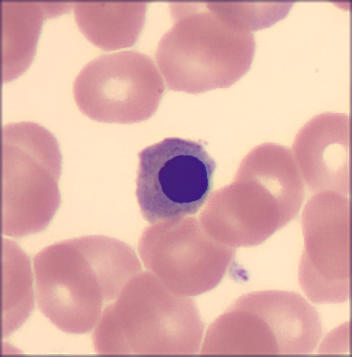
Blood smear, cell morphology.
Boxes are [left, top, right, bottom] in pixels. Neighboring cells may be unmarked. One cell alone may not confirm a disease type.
[133, 136, 215, 219]: erythroblast